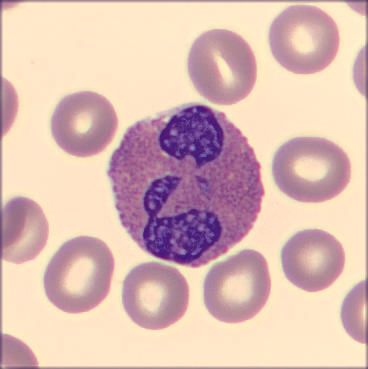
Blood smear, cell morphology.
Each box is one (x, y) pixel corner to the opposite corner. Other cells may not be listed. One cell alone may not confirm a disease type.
(106, 102) to (265, 268): eosinophil